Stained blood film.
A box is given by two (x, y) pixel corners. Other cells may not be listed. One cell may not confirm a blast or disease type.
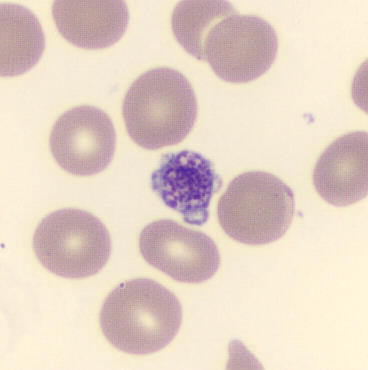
Giant platelet: (148, 148)-(222, 225)